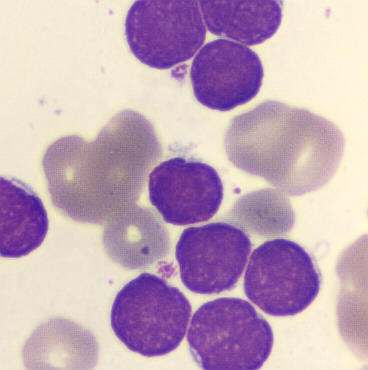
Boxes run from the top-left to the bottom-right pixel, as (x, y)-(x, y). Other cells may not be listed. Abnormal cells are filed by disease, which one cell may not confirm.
Peripheral blood smear.
4 cells are marked: follicular lymphoma cell (4).
(108, 271)-(191, 356): follicular lymphoma cell
(146, 154)-(225, 225): follicular lymphoma cell
(175, 220)-(251, 296): follicular lymphoma cell
(190, 40)-(264, 111): follicular lymphoma cell